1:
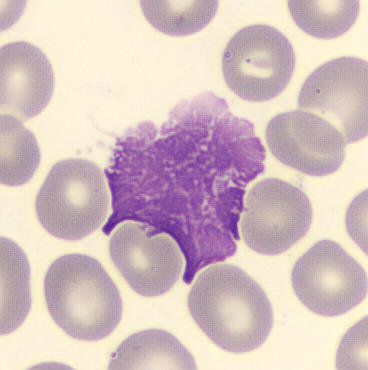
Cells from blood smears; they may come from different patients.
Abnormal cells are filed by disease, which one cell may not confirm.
Lysed cell.
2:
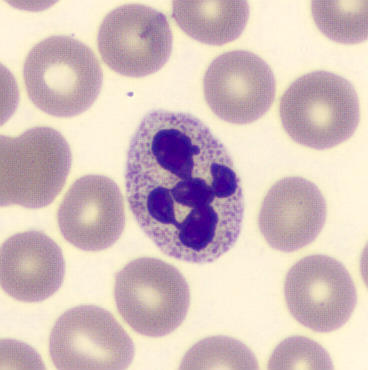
Neutrophil.
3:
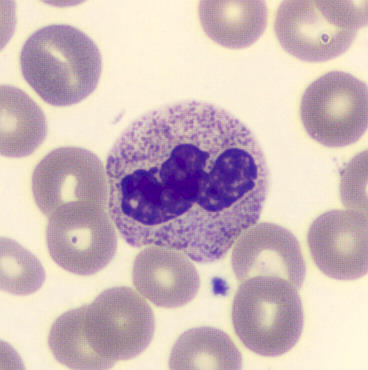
Neutrophil.
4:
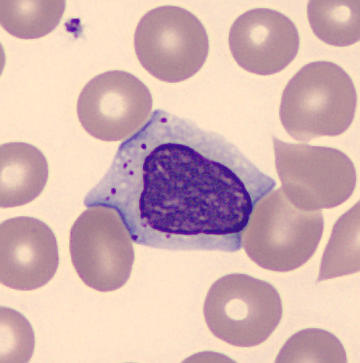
Large granular lymphocyte.